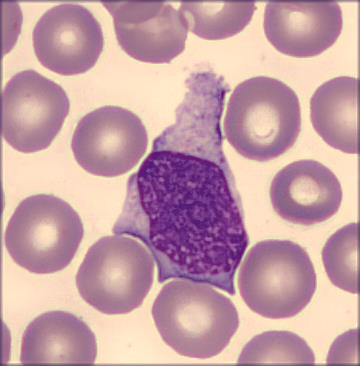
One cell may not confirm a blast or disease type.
Blood smear, cell morphology.
The cell is a hyperbasophilic/activated lymphocyte.